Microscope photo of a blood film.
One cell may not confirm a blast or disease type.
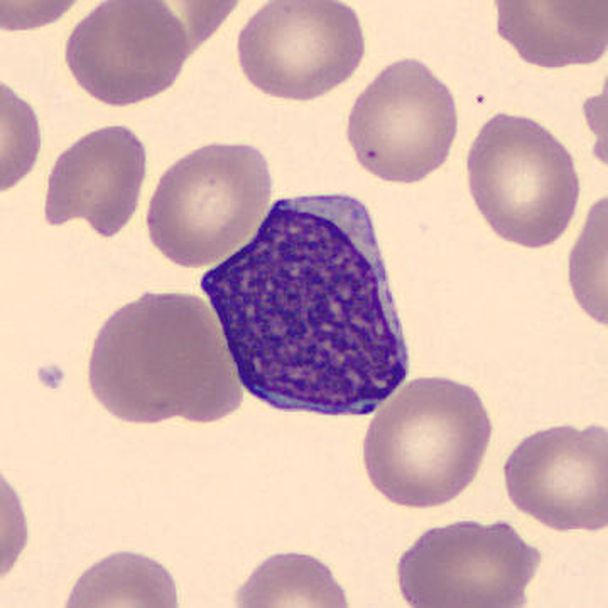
Myeloblast.